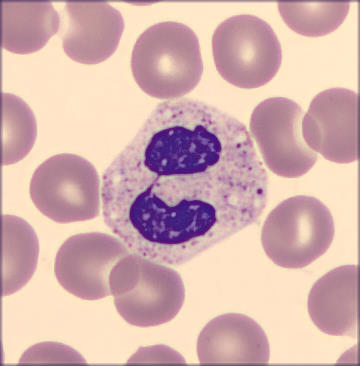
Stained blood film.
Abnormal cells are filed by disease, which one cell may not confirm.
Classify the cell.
This is a neutrophil.